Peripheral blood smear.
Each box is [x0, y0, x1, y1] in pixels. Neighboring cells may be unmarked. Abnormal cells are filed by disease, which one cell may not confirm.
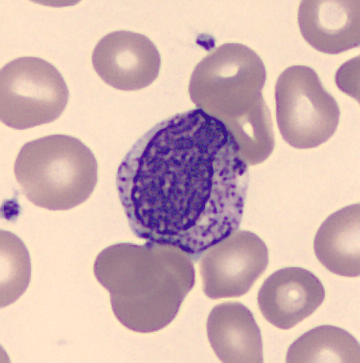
Myelocyte: [114, 107, 251, 259]